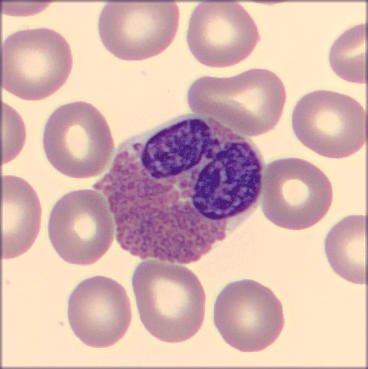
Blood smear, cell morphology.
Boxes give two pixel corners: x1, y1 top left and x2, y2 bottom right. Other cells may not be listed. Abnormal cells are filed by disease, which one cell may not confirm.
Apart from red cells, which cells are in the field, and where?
Eosinophil: x1=98 y1=114 x2=264 y2=266